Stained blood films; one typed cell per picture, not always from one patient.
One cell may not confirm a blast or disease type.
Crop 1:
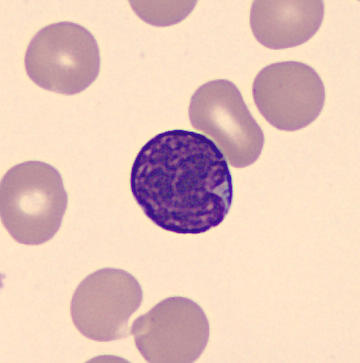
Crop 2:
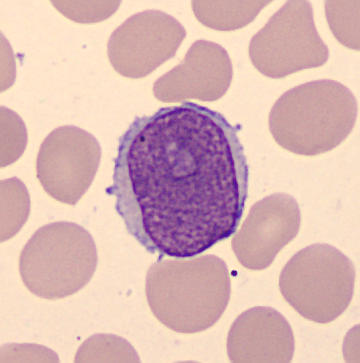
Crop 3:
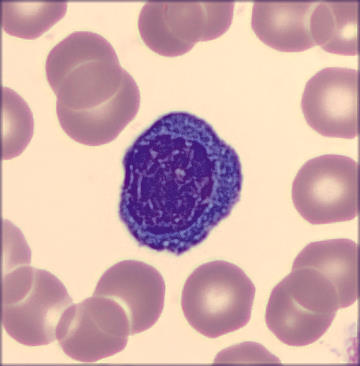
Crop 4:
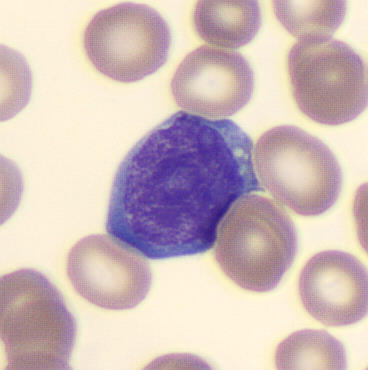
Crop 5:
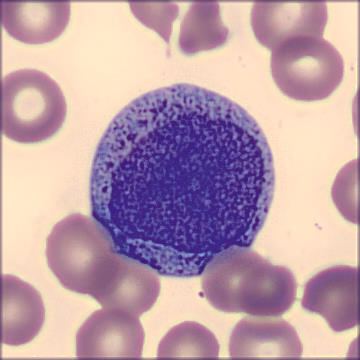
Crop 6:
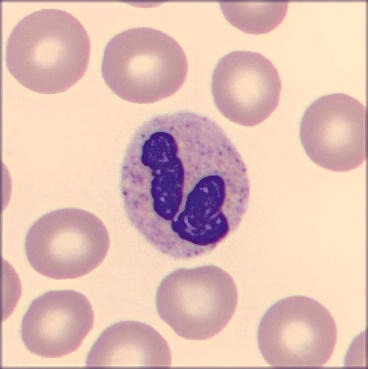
Crop 1: lymphoblast
Crop 2: mantle cell lymphoma cell
Crop 3: hyperbasophilic/activated lymphocyte
Crop 4: mantle cell lymphoma cell
Crop 5: acute promyelocytic leukemia (AML-M3) cell
Crop 6: neutrophil